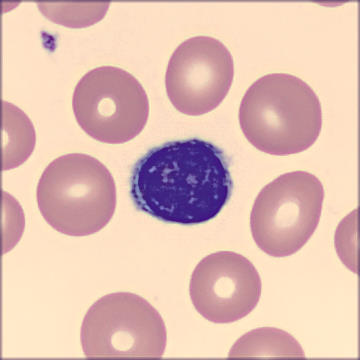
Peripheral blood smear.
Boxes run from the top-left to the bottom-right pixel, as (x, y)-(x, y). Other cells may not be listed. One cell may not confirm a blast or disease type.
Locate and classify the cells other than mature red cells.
Chronic lymphocytic leukemia cell: (128, 134)-(235, 225)